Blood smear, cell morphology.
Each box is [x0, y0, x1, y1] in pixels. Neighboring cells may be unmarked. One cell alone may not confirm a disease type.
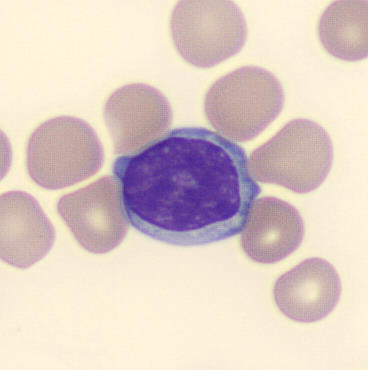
[112, 123, 261, 251]: lymphocyte